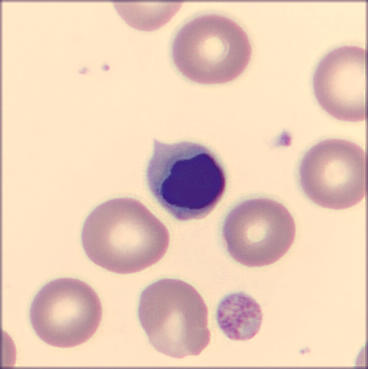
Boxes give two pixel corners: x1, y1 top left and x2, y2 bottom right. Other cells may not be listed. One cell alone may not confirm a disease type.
Blood smear, cell morphology.
Erythroblast: x1=143 y1=139 x2=227 y2=221